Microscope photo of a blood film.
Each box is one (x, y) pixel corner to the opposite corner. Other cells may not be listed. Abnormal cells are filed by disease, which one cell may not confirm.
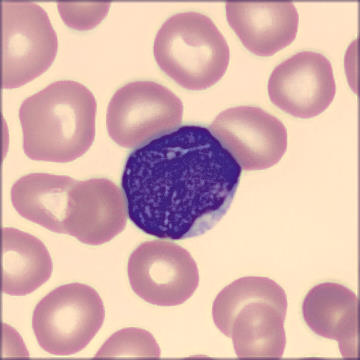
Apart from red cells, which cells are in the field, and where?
Undifferentiated blast: (119, 122) to (242, 240)